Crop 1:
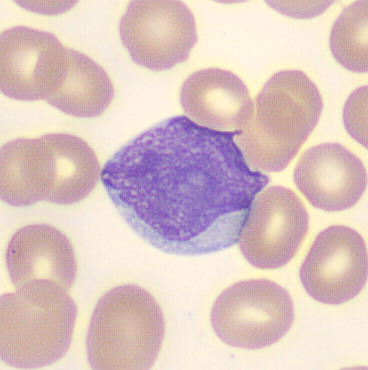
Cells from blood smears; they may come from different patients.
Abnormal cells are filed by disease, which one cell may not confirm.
Undifferentiated blast.
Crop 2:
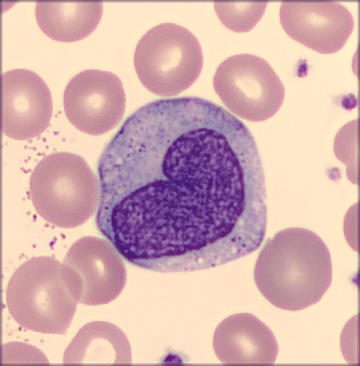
Monocyte.
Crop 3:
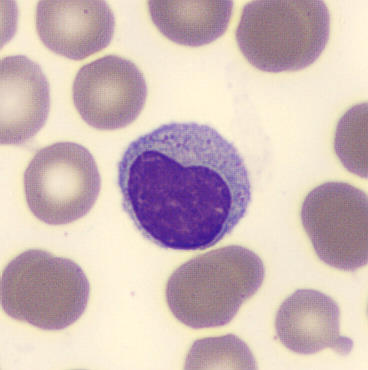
Large granular lymphocyte.
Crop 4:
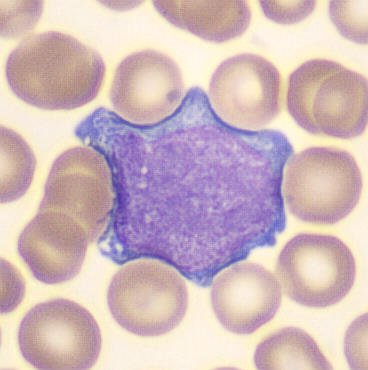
Undifferentiated blast.